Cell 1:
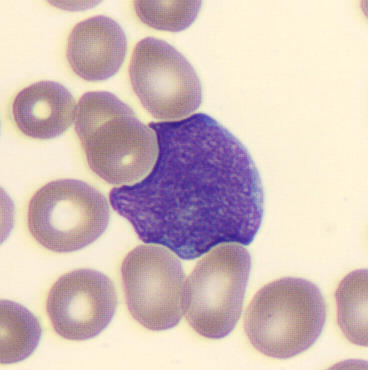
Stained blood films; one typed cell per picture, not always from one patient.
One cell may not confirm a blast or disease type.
Myeloblast.
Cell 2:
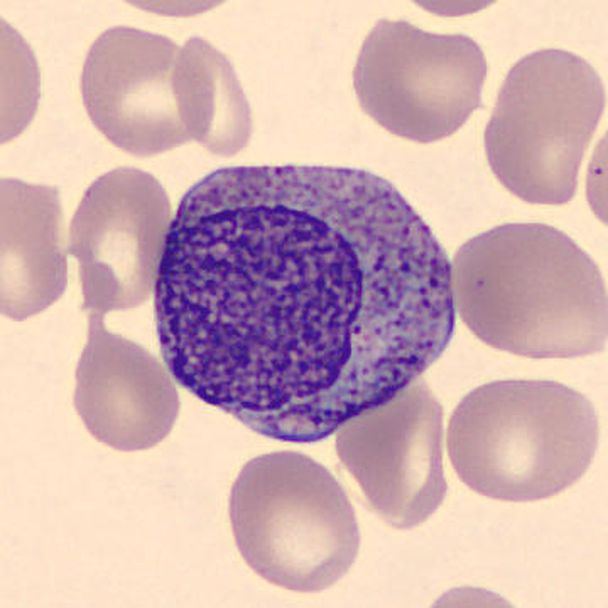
Promyelocyte.
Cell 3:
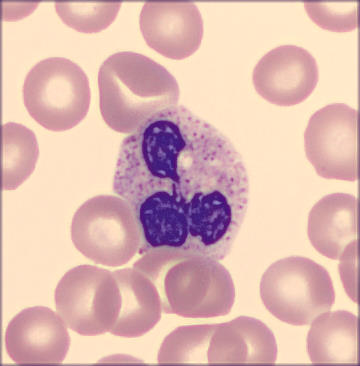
Neutrophil.
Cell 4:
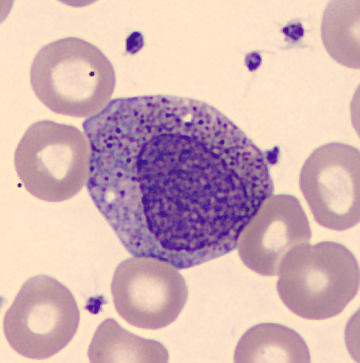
Myelocyte.
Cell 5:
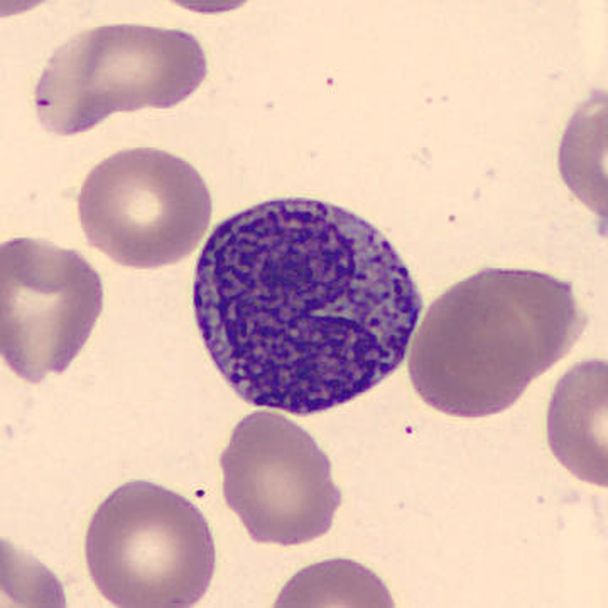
Metamyelocyte.
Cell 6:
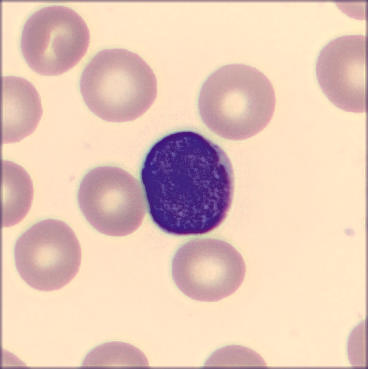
Chronic lymphocytic leukemia cell.